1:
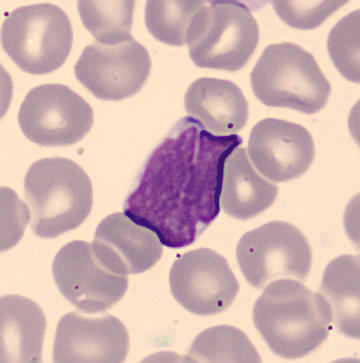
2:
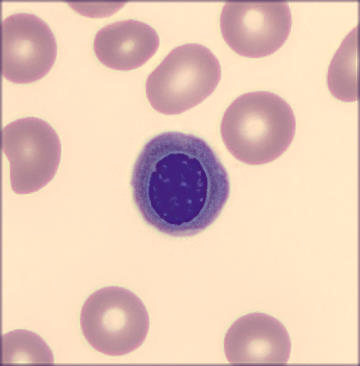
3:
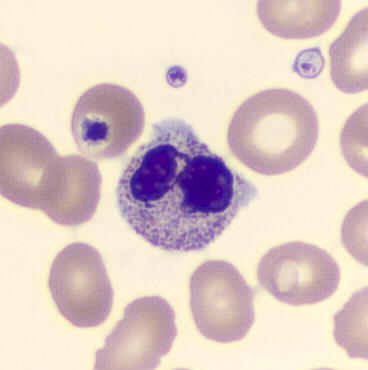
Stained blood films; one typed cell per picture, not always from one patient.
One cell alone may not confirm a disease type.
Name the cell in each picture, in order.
1: follicular lymphoma cell
2: erythroblast
3: neutrophil